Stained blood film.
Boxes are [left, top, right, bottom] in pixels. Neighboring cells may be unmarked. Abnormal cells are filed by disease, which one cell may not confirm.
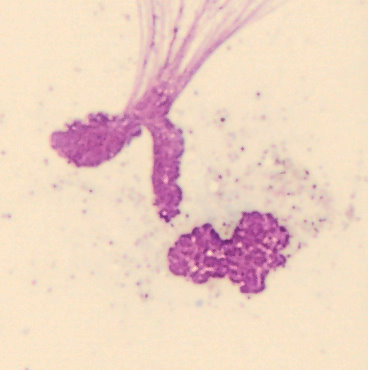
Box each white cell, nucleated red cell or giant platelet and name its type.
Lysed cell: [30, 84, 199, 202]
Lysed cell: [171, 228, 307, 288]